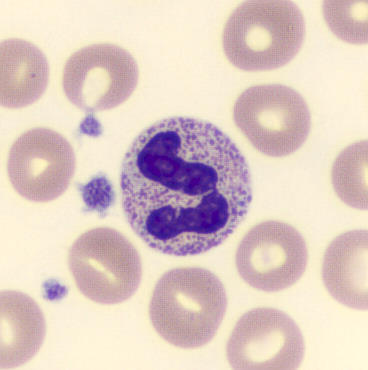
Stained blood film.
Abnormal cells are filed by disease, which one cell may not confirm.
Classified as a neutrophil.